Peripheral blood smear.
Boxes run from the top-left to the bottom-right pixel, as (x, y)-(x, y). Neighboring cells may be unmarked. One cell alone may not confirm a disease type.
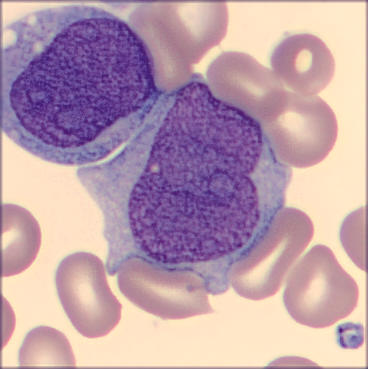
(1, 5)-(160, 168): monoblast
(85, 73)-(288, 293): monoblast